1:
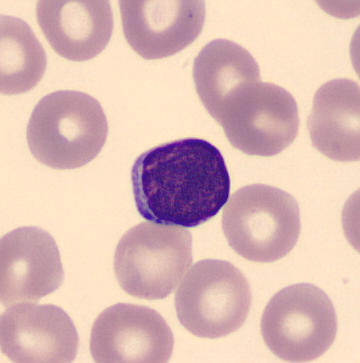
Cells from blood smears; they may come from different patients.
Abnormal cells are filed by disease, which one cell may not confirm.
Chronic lymphocytic leukemia cell.
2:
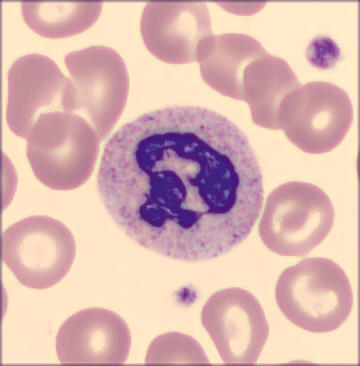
Neutrophil.
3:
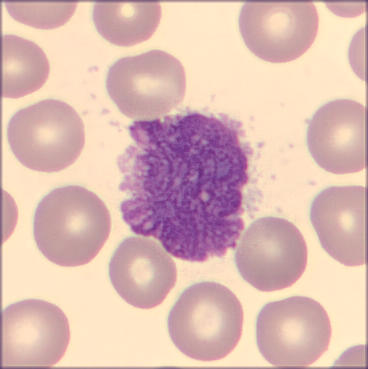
Lysed cell.